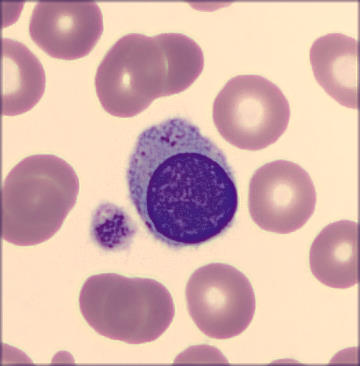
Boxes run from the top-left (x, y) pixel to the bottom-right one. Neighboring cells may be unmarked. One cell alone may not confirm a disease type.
Blood smear, cell morphology.
Large granular lymphocyte: (125, 116) to (238, 248)